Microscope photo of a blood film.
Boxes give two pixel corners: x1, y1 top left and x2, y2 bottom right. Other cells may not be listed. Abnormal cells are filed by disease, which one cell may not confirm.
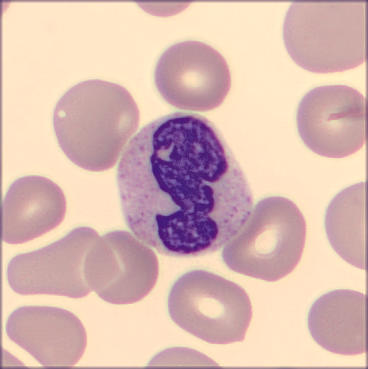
x1=113 y1=112 x2=251 y2=259: neutrophil